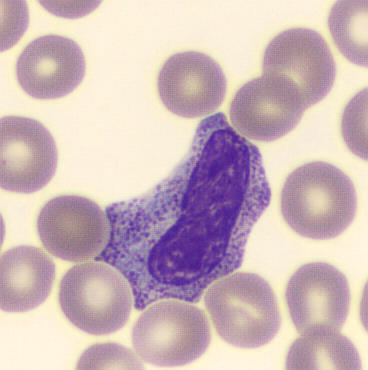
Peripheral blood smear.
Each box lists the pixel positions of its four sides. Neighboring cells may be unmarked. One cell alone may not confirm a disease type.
Myelocyte: left=95, top=107, right=271, bottom=312